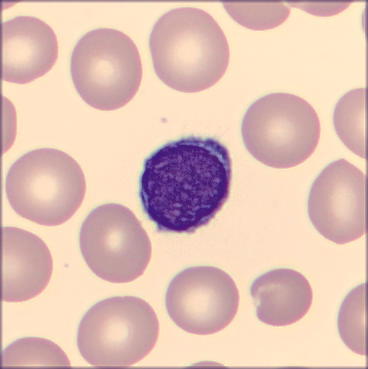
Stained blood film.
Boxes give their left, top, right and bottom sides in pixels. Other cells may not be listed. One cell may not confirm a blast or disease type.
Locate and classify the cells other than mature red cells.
Lymphocyte: left=136, top=133, right=233, bottom=234